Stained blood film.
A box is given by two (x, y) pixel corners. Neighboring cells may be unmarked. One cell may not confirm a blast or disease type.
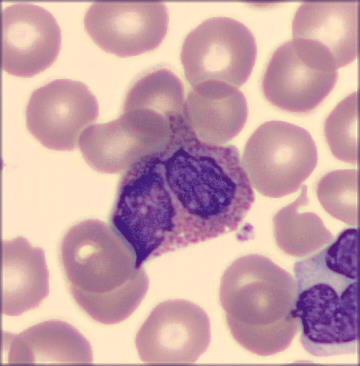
(109, 126)-(254, 259): eosinophil
(292, 225)-(358, 363): eosinophil